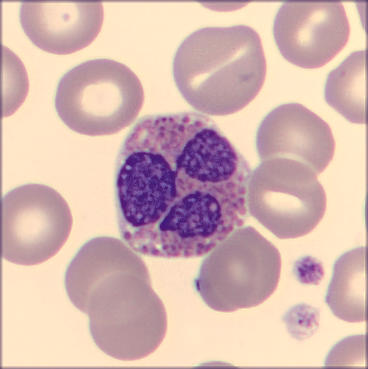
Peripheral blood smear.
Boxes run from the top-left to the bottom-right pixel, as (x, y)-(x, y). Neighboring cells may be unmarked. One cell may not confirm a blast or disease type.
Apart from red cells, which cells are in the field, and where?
Eosinophil: (111, 110)-(249, 261)